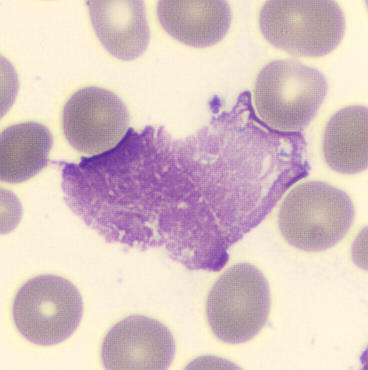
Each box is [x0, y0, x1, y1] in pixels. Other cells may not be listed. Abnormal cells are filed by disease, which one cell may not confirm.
Peripheral blood smear.
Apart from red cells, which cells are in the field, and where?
Lysed cell: [61, 103, 313, 274]